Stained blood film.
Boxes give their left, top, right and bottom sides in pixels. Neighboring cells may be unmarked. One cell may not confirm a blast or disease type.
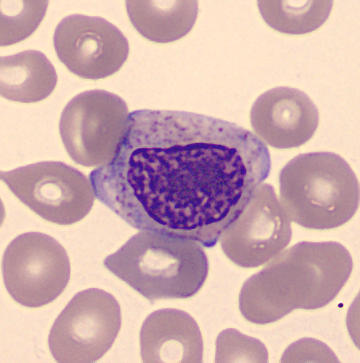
left=87, top=104, right=271, bottom=248: myelocyte